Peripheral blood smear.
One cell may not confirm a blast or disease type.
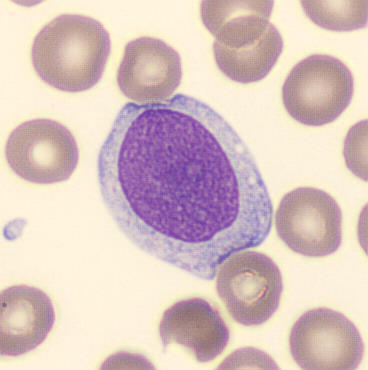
Cell type: monoblast.